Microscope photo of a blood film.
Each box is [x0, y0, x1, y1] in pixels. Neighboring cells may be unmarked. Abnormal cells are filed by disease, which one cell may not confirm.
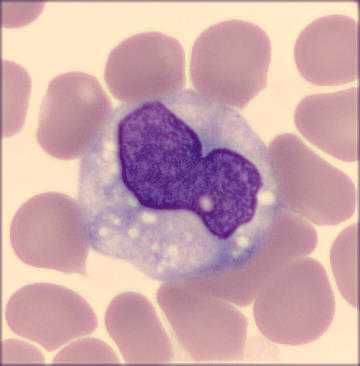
Monocyte: [79, 88, 266, 288]